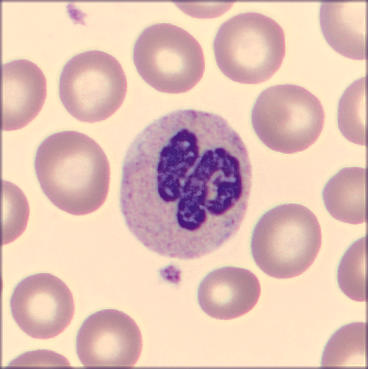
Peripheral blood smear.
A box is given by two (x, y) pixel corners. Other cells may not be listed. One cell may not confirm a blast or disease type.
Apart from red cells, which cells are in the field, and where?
Neutrophil: (117, 105)-(254, 259)